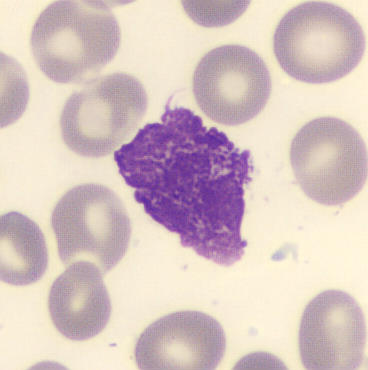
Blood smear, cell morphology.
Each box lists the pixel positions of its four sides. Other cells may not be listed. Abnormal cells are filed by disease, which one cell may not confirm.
Lysed cell: left=113, top=104, right=257, bottom=267